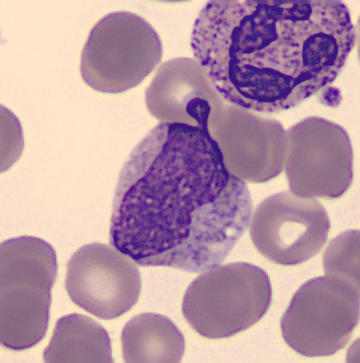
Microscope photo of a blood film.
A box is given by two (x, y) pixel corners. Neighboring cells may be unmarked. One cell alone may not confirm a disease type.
(106, 120)-(250, 273): myelocyte